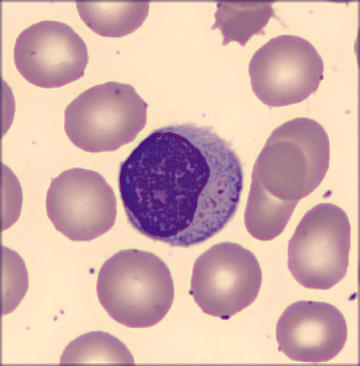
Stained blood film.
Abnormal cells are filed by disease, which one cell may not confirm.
This is a large granular lymphocyte.